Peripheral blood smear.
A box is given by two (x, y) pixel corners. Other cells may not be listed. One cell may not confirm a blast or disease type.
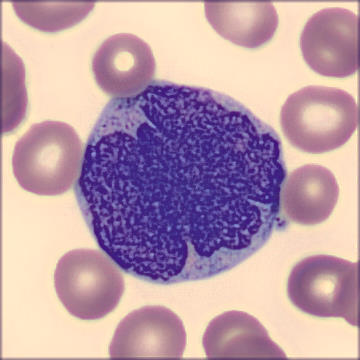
Acute promyelocytic leukemia (AML-M3) cell: (75, 77)-(286, 287)